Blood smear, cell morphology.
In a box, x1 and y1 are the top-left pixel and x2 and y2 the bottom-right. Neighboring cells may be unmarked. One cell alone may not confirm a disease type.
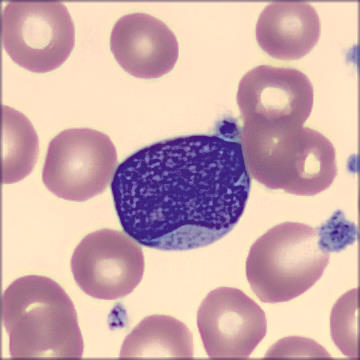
x1=109 y1=121 x2=253 y2=254: myeloblast